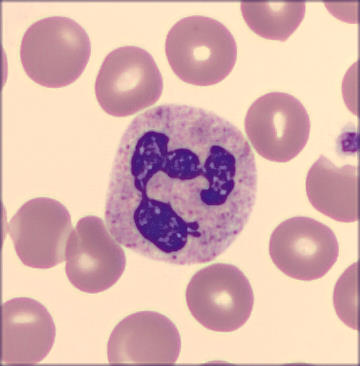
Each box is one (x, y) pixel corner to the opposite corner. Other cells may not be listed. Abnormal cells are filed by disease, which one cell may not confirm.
Blood smear, cell morphology.
(104, 103) to (258, 267): neutrophil